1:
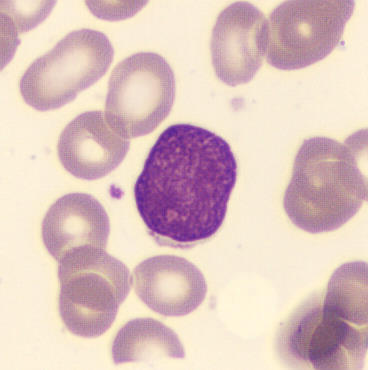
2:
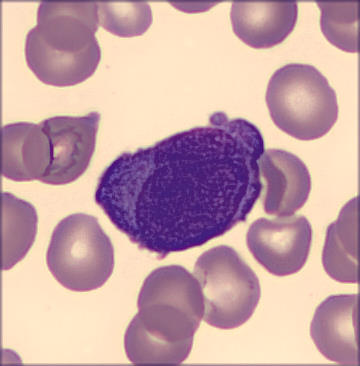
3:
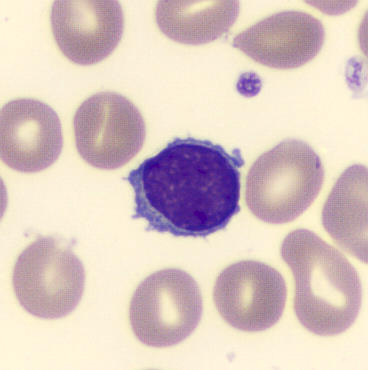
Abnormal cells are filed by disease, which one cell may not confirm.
Separate pictures from peripheral blood smears.
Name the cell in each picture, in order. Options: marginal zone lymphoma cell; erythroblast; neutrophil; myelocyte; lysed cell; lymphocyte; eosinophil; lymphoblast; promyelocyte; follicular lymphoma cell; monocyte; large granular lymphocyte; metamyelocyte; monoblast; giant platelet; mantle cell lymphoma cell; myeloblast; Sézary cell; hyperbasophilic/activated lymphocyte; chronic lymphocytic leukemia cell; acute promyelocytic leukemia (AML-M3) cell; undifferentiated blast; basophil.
1: lymphoblast
2: acute promyelocytic leukemia (AML-M3) cell
3: lymphocyte